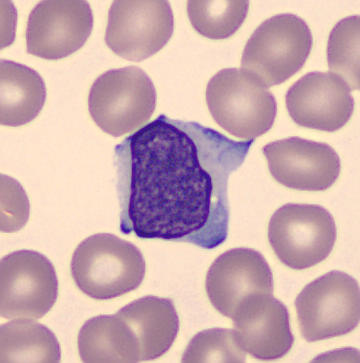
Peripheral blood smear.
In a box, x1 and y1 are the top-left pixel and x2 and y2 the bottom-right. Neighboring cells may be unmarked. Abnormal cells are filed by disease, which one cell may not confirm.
Hyperbasophilic/activated lymphocyte: x1=111 y1=113 x2=249 y2=251